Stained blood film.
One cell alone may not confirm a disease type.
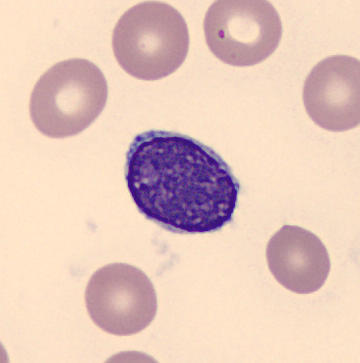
Classified as a lymphoblast.